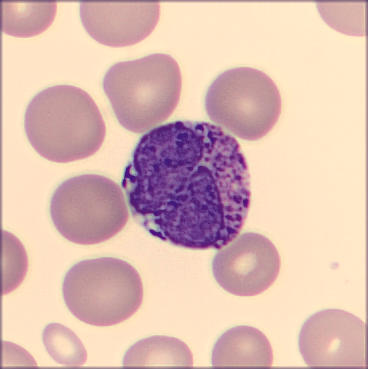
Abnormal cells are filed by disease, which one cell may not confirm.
Peripheral blood smear.
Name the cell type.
Basophil.